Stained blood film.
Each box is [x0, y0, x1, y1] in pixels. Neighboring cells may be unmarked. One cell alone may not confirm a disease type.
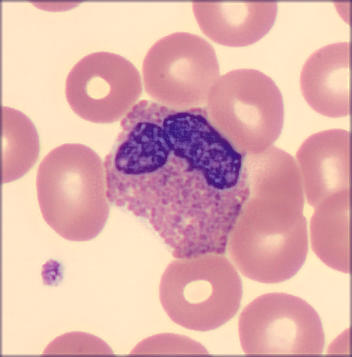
[103, 99, 250, 258]: eosinophil